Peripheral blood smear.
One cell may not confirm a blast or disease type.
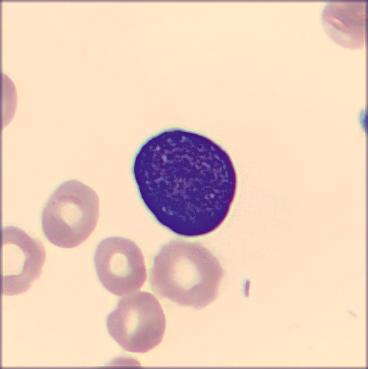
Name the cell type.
Lymphoblast.